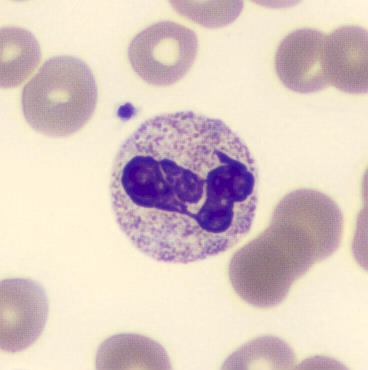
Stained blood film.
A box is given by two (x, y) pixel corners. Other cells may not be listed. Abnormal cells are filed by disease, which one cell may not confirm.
Neutrophil: (107, 108)-(260, 267)